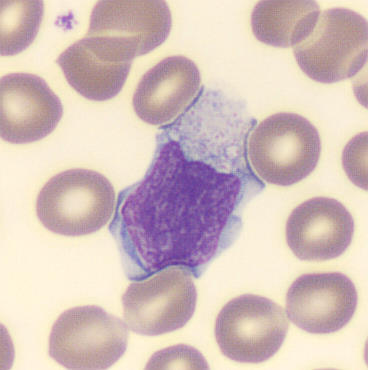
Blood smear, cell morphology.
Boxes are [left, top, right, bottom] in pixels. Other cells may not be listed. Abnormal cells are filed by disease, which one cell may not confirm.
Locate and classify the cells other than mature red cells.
Hyperbasophilic/activated lymphocyte: [110, 84, 265, 290]